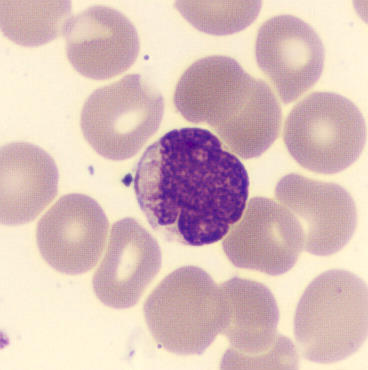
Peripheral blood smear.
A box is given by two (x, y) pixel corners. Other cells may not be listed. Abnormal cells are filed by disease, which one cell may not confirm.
(134, 124)-(250, 248): myeloblast